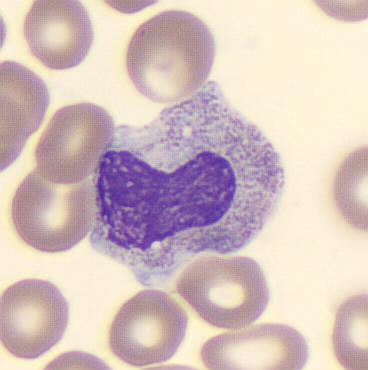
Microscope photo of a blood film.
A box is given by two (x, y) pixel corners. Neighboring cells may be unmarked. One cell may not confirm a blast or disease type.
Metamyelocyte: (90, 78)-(285, 287)